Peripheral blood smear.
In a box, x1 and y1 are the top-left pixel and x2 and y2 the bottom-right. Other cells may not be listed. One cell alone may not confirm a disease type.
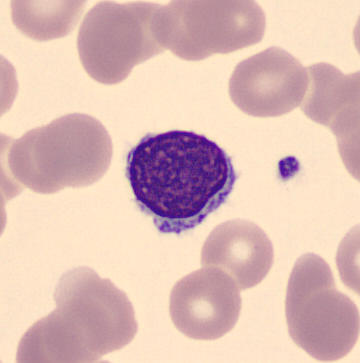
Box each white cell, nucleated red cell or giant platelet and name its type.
Marginal zone lymphoma cell: x1=124 y1=127 x2=237 y2=235